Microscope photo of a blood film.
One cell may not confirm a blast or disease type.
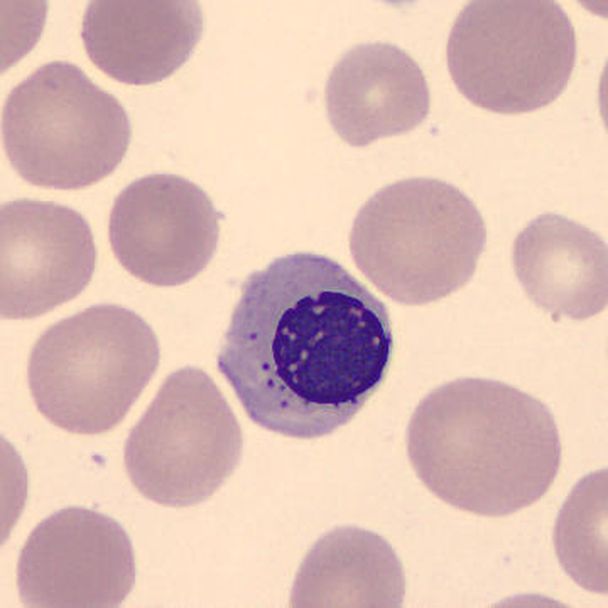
Cell type: erythroblast.